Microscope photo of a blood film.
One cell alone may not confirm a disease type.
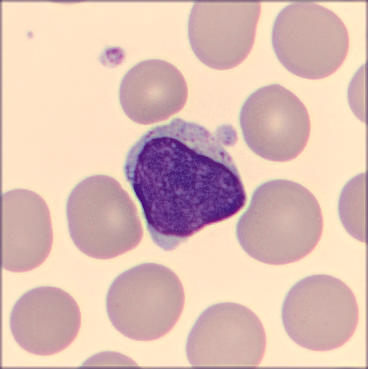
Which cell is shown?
Large granular lymphocyte.